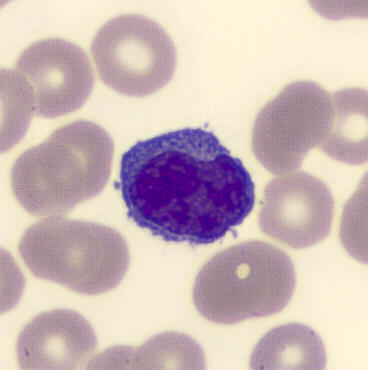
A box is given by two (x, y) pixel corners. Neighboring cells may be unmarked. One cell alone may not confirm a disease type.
Stained blood film.
Hyperbasophilic/activated lymphocyte: (117, 123)-(257, 249)